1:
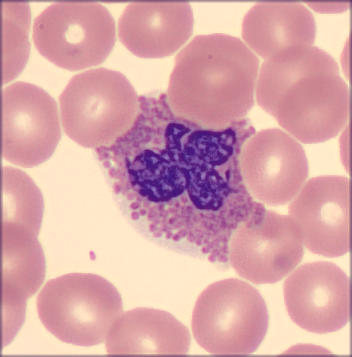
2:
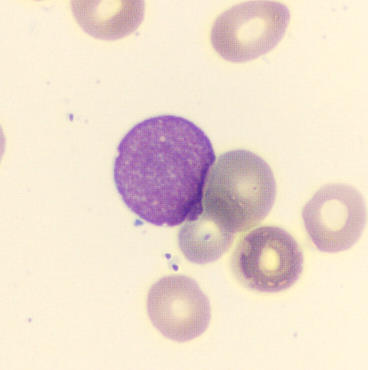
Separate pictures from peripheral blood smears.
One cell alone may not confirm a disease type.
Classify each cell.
1: eosinophil
2: lymphoblast